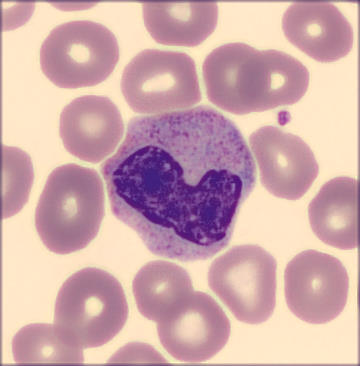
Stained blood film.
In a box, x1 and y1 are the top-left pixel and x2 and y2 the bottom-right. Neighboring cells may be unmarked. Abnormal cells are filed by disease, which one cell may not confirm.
Metamyelocyte: x1=101 y1=108 x2=256 y2=264